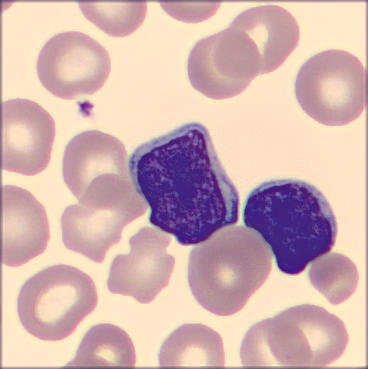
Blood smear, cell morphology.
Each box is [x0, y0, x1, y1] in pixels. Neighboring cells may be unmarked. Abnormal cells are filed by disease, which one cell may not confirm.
[128, 120, 240, 247]: chronic lymphocytic leukemia cell
[242, 175, 337, 274]: chronic lymphocytic leukemia cell